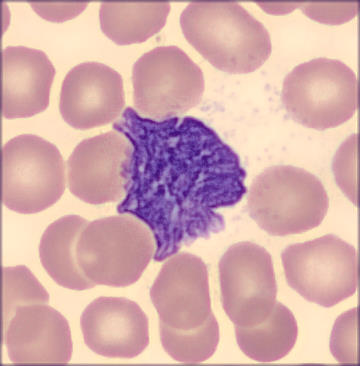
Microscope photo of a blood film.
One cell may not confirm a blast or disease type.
Lysed cell.